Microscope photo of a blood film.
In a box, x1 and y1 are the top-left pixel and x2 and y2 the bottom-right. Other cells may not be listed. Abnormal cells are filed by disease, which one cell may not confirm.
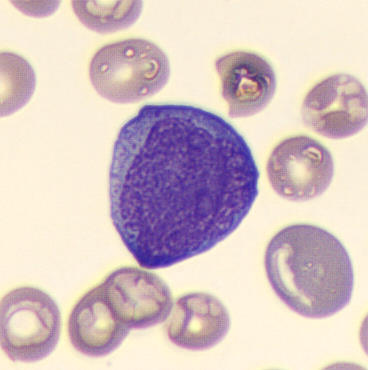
Acute promyelocytic leukemia (AML-M3) cell: x1=103 y1=100 x2=262 y2=272